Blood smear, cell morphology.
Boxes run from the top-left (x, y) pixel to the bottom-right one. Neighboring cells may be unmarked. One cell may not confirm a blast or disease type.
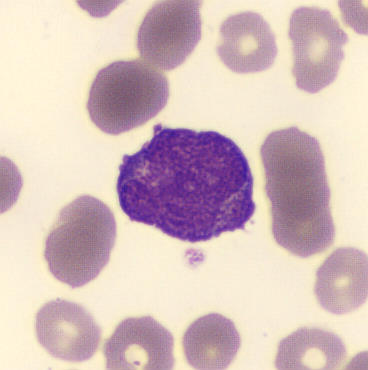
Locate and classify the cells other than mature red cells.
Acute promyelocytic leukemia (AML-M3) cell: (115, 122) to (259, 243)